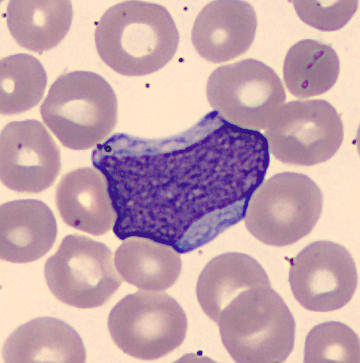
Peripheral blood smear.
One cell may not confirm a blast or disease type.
Classified as a myeloblast.